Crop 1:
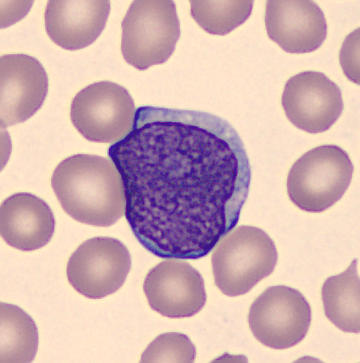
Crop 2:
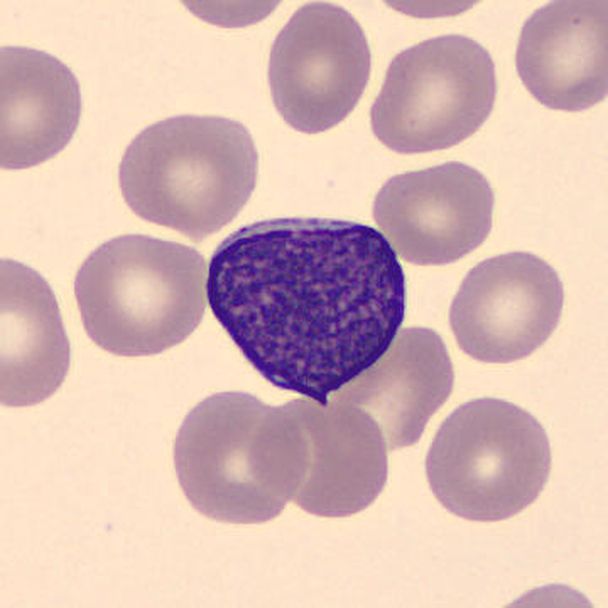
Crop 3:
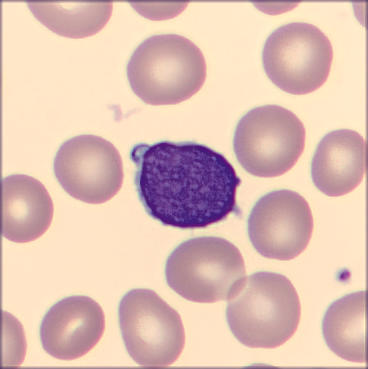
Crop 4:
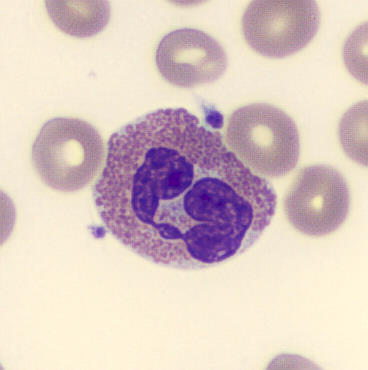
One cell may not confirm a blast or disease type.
Stained blood films; one typed cell per picture, not always from one patient.
Crop 1: lymphoblast
Crop 2: undifferentiated blast
Crop 3: follicular lymphoma cell
Crop 4: eosinophil